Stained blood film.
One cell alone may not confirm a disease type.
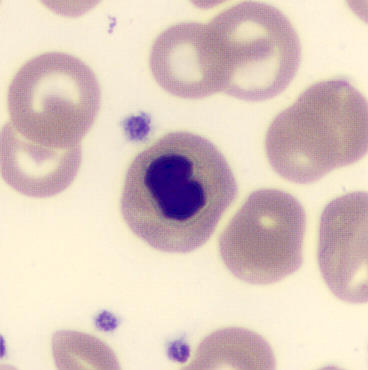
Cell type: erythroblast.